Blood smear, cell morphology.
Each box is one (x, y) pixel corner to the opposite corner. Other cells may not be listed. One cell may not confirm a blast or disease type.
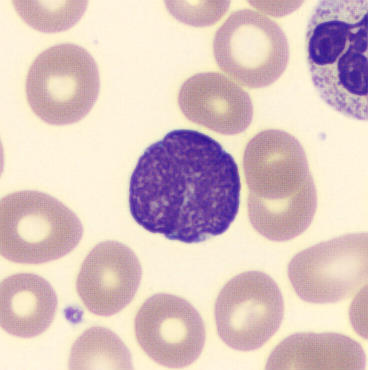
Mantle cell lymphoma cell: (127, 126) to (243, 246)